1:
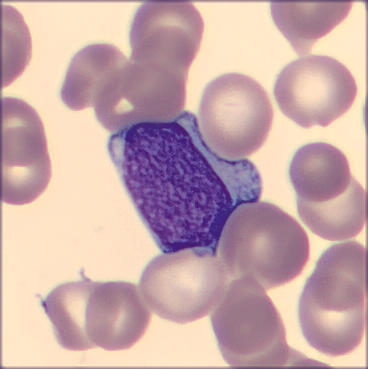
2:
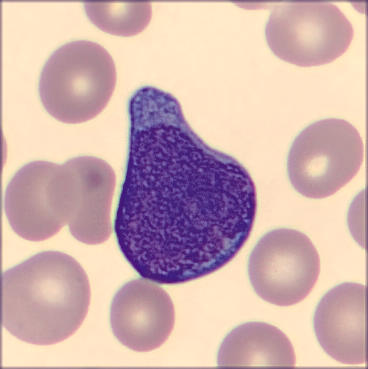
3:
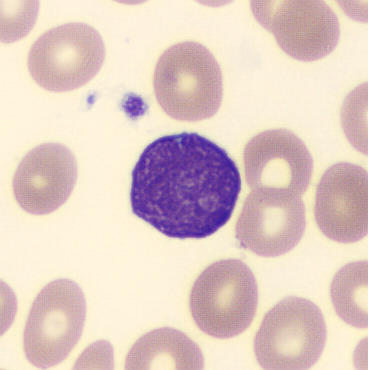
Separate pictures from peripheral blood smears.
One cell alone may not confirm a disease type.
1: myeloblast
2: myeloblast
3: mantle cell lymphoma cell